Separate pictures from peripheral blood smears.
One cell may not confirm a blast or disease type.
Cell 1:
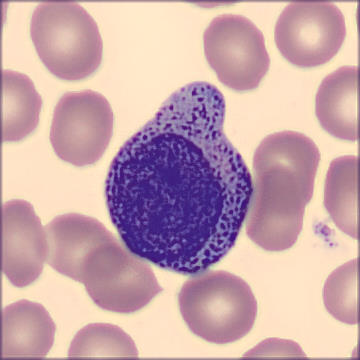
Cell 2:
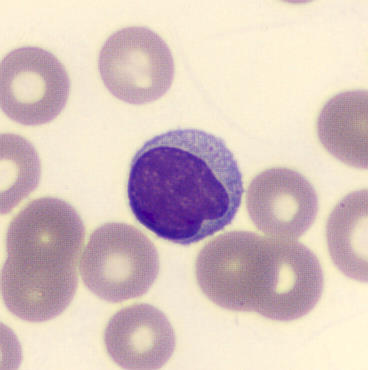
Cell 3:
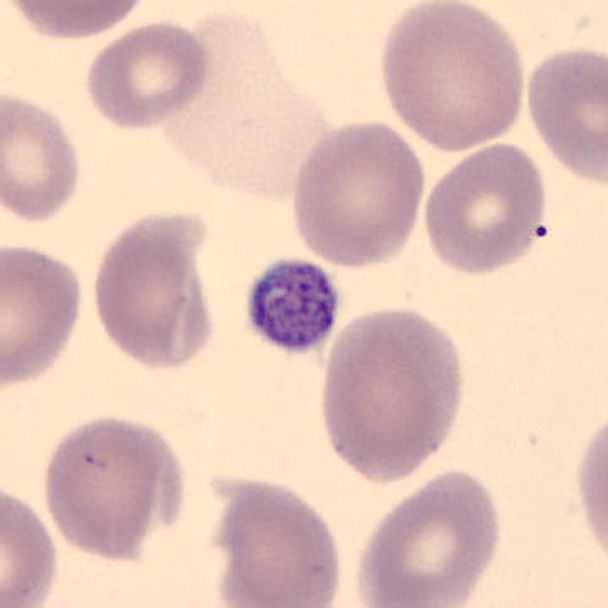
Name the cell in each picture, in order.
Cell 1: acute promyelocytic leukemia (AML-M3) cell
Cell 2: lymphocyte
Cell 3: giant platelet